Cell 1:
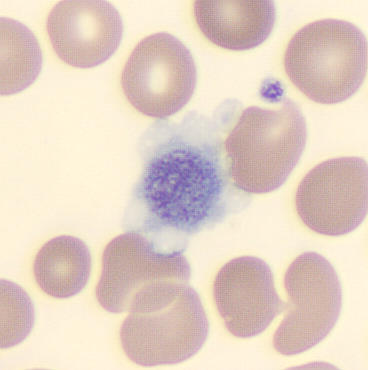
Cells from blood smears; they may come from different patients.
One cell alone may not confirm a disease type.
Giant platelet.
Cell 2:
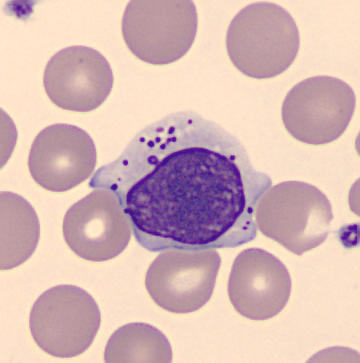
Large granular lymphocyte.